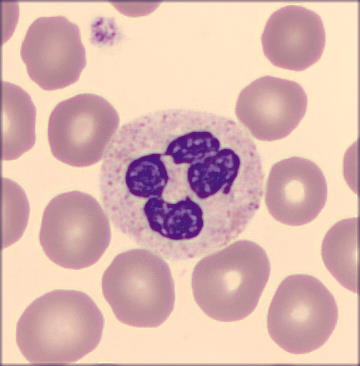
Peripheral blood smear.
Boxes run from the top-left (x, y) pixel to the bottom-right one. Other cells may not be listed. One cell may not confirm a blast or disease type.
(98, 106) to (263, 262): neutrophil